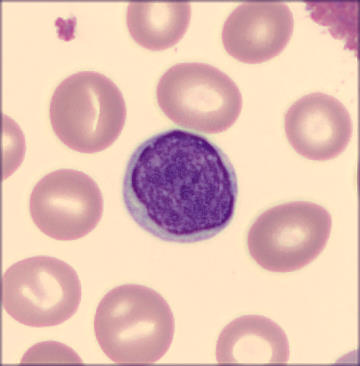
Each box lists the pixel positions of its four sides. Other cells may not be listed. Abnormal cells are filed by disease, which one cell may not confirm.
Blood smear, cell morphology.
Chronic lymphocytic leukemia cell: left=122, top=127, right=239, bottom=245